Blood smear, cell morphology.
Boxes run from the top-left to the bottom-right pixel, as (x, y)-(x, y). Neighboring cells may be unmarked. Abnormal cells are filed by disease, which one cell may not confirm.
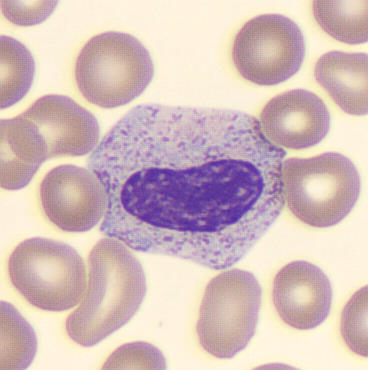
(89, 97)-(289, 275): metamyelocyte